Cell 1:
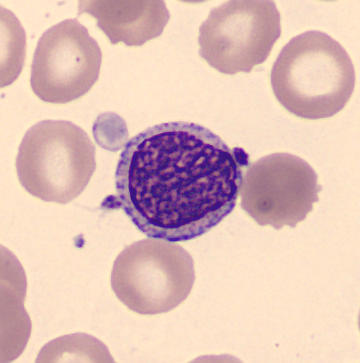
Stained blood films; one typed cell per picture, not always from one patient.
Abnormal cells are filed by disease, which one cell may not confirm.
Myelocyte.
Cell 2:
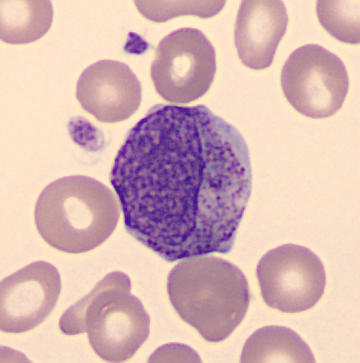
Promyelocyte.
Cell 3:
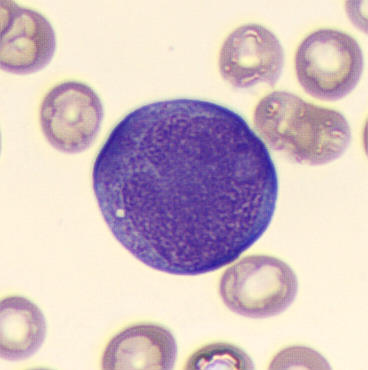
Acute promyelocytic leukemia (AML-M3) cell.